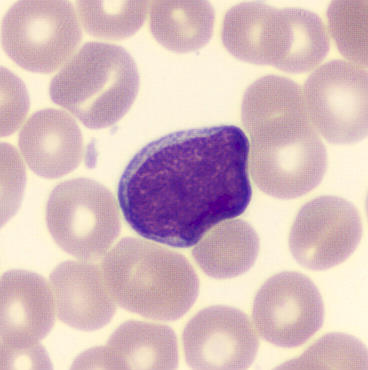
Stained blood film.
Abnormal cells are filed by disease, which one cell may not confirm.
Follicular lymphoma cell.